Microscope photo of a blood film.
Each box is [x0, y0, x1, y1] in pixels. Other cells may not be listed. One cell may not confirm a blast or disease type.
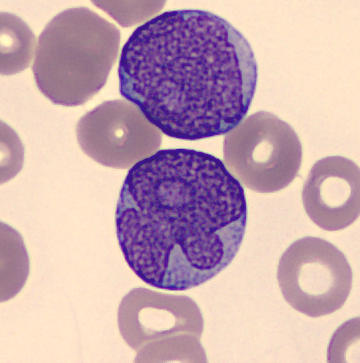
Myeloblast: [111, 147, 250, 293]
Myeloblast: [118, 6, 257, 144]